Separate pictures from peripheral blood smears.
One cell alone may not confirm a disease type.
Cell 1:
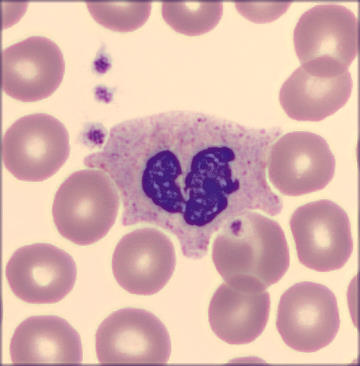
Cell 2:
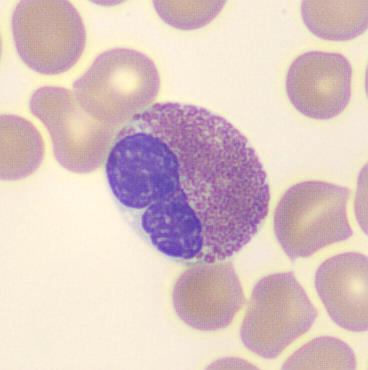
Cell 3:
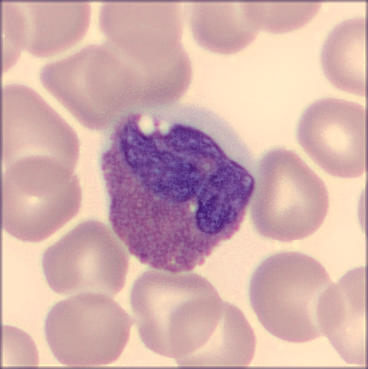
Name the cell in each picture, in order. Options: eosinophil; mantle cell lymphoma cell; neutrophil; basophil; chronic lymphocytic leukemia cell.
Cell 1: neutrophil
Cell 2: eosinophil
Cell 3: eosinophil